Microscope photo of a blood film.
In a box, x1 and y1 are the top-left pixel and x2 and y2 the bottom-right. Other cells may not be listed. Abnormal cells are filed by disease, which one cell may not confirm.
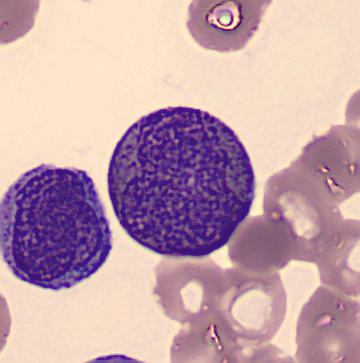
Monoblast: x1=0 y1=161 x2=114 y2=291
Monoblast: x1=105 y1=101 x2=257 y2=258